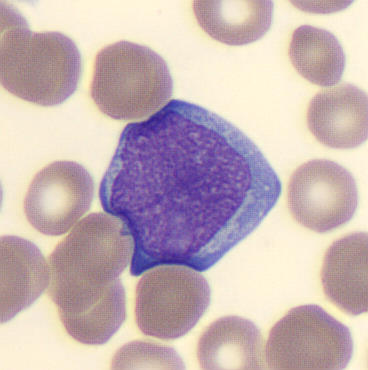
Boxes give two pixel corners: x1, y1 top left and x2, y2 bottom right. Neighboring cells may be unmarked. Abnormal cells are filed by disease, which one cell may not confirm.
Microscope photo of a blood film.
x1=98 y1=95 x2=282 y2=280: undifferentiated blast